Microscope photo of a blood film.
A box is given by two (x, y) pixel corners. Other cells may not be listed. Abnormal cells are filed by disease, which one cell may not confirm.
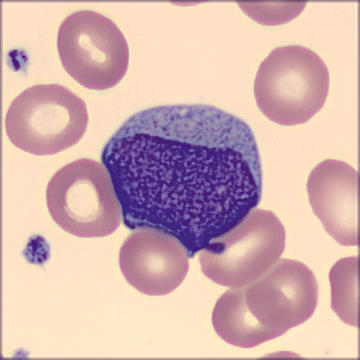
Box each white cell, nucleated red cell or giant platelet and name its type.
Myeloblast: (101, 101)-(265, 256)